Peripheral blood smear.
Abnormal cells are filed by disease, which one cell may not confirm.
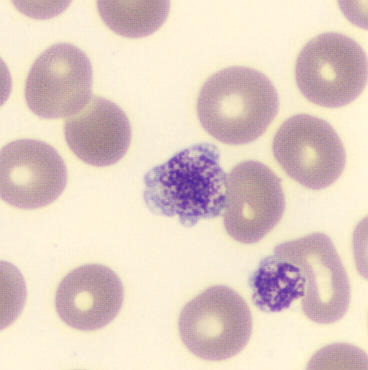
Giant platelet.